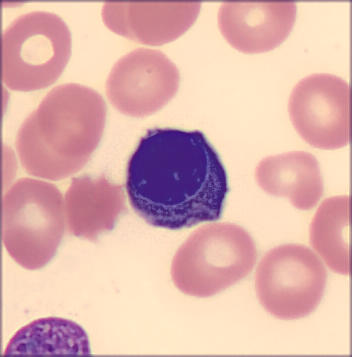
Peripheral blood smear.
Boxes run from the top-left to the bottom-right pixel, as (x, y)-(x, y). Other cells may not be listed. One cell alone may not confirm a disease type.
(125, 124)-(230, 231): erythroblast